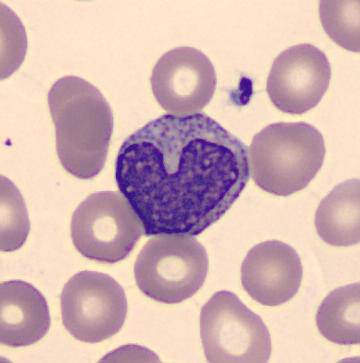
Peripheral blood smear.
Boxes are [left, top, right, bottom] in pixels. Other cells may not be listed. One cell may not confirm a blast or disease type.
[113, 110, 250, 238]: metamyelocyte